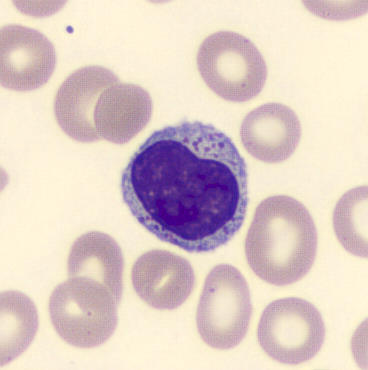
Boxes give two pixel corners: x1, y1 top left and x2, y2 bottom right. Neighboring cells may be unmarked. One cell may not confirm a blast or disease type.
Blood smear, cell morphology.
Large granular lymphocyte: x1=119 y1=118 x2=253 y2=255